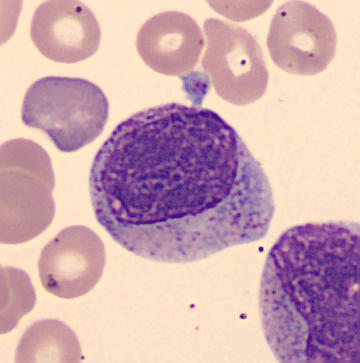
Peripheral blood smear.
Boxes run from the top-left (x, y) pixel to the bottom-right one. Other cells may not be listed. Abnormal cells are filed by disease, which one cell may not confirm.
(85, 100) to (276, 266): large granular lymphocyte